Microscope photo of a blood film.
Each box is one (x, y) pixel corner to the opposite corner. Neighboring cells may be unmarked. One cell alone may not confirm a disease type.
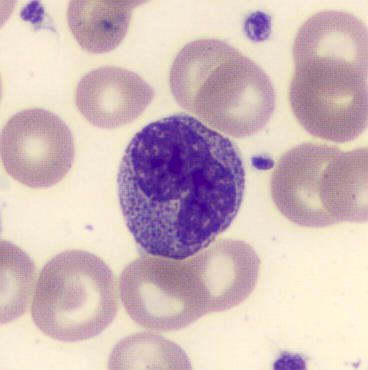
Metamyelocyte: (112, 112) to (247, 263)